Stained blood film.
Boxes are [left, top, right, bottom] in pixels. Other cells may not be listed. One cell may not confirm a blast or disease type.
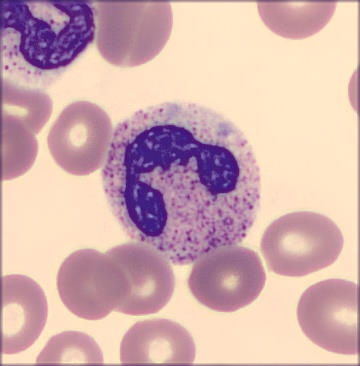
Neutrophil: [100, 100, 261, 266]